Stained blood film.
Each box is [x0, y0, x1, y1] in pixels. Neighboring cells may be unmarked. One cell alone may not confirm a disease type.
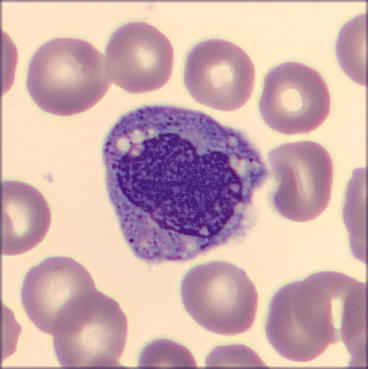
Monocyte: [100, 101, 264, 265]